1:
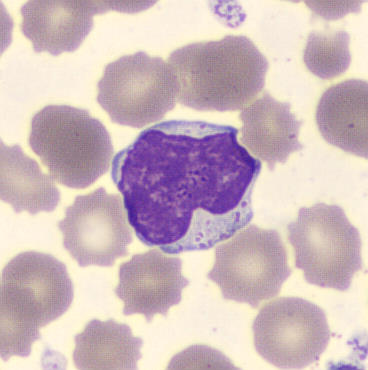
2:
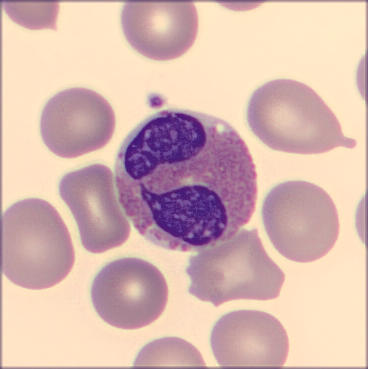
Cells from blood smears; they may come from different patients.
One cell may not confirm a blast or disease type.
1: large granular lymphocyte
2: eosinophil